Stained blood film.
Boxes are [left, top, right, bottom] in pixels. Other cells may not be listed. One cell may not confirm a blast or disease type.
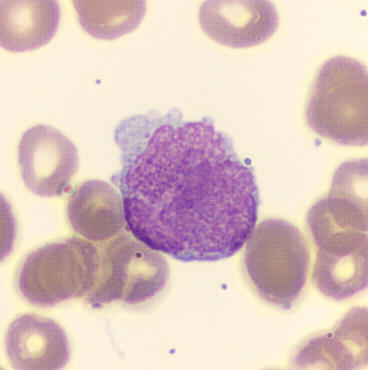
Acute promyelocytic leukemia (AML-M3) cell: [113, 107, 262, 265]